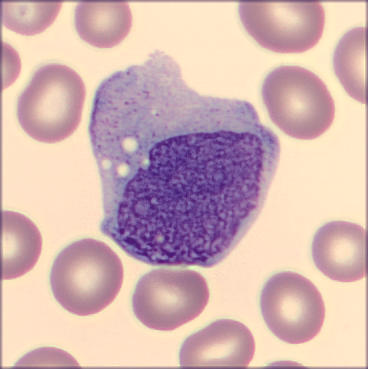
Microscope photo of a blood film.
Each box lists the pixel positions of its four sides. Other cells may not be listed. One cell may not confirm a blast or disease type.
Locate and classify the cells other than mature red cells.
Monocyte: left=86, top=52, right=276, bottom=269